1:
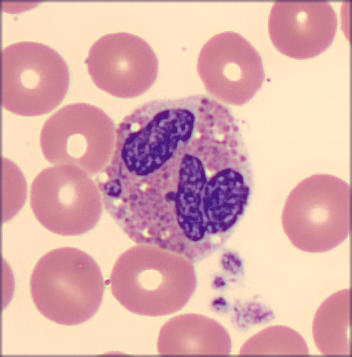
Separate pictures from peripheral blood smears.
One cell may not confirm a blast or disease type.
Eosinophil.
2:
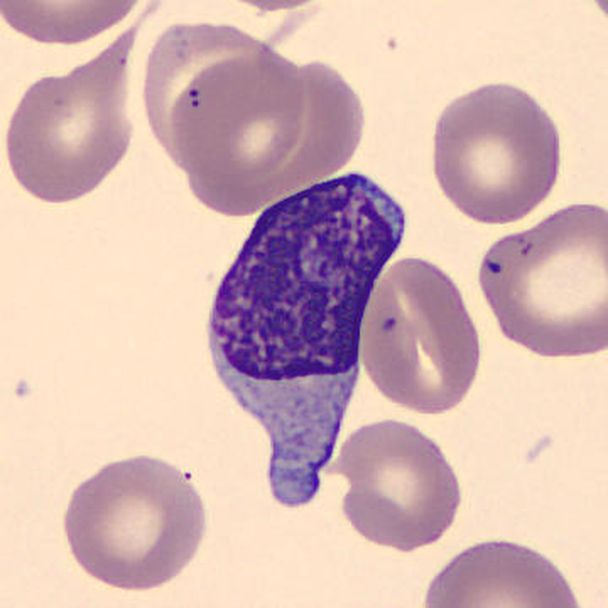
Myeloblast.
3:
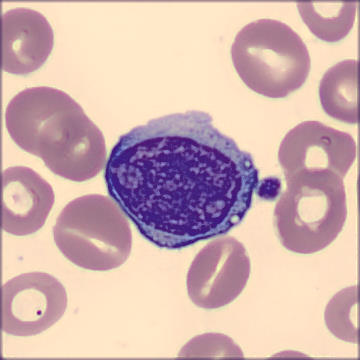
Mantle cell lymphoma cell.
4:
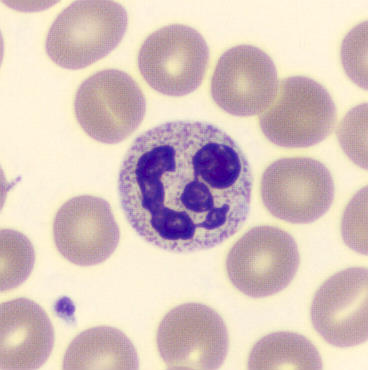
Neutrophil.